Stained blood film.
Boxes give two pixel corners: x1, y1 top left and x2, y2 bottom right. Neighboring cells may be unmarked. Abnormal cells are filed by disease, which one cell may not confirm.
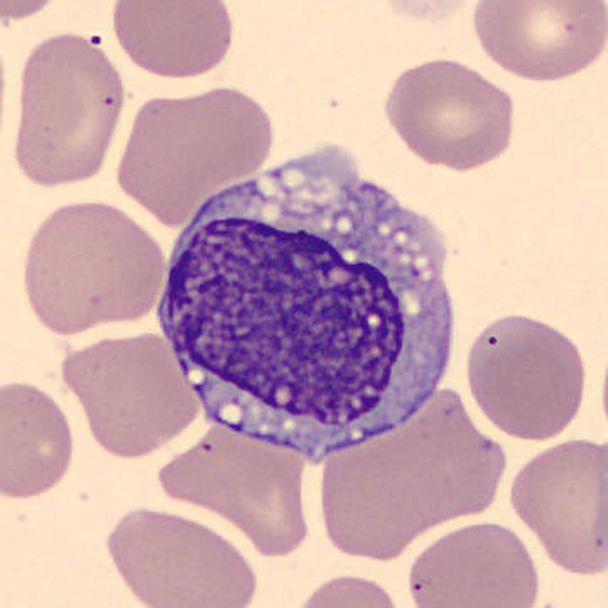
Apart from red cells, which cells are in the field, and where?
Monoblast: x1=161 y1=148 x2=451 y2=467